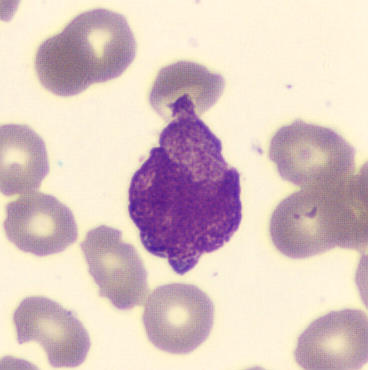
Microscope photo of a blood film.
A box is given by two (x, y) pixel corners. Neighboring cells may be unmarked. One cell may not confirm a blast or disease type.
(124, 109)-(245, 274): acute promyelocytic leukemia (AML-M3) cell